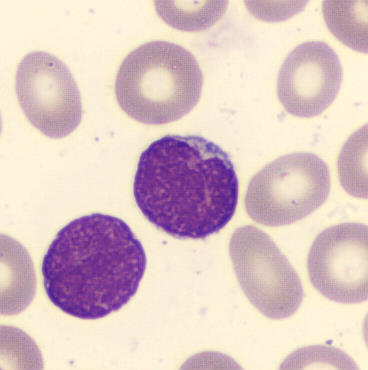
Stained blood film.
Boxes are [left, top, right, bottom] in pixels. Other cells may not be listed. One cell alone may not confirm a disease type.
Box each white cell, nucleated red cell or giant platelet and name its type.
Mantle cell lymphoma cell: [41, 210, 148, 319]
Mantle cell lymphoma cell: [132, 132, 240, 241]